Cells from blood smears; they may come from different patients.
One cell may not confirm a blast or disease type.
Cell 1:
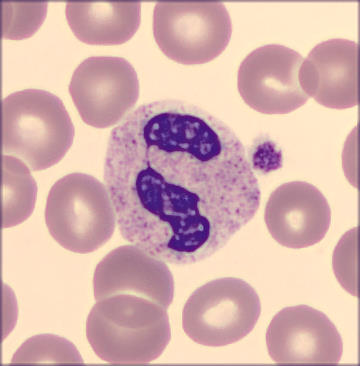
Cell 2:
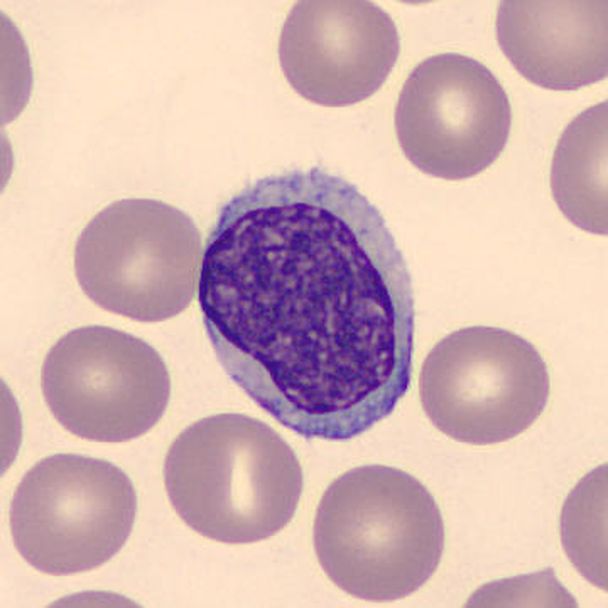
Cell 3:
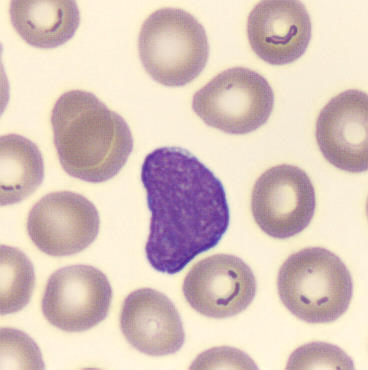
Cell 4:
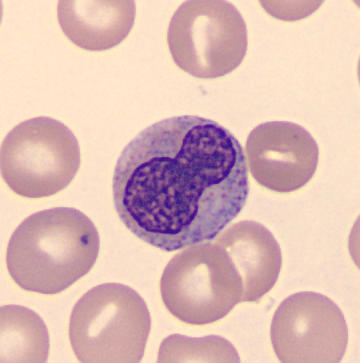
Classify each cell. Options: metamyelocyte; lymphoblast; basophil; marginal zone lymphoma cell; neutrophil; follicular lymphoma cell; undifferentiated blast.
Cell 1: neutrophil
Cell 2: marginal zone lymphoma cell
Cell 3: lymphoblast
Cell 4: metamyelocyte